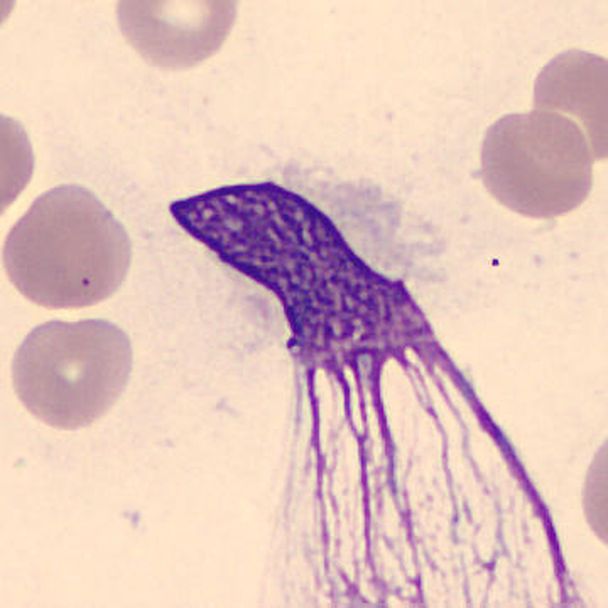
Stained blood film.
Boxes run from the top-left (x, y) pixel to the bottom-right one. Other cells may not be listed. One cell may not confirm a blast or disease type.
(165, 121) to (445, 417): lysed cell